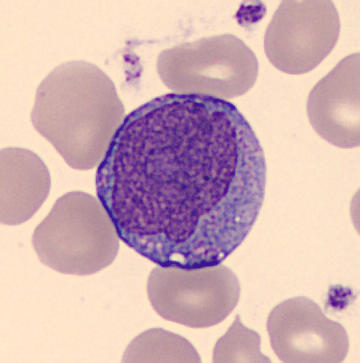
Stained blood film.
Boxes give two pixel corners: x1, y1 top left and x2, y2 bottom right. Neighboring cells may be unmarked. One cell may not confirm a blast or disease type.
x1=92 y1=88 x2=268 y2=272: monoblast